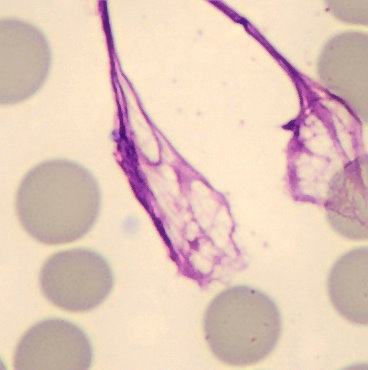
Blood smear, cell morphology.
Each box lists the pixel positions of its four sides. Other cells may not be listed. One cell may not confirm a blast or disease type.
Lysed cell: left=99, top=2, right=242, bottom=305